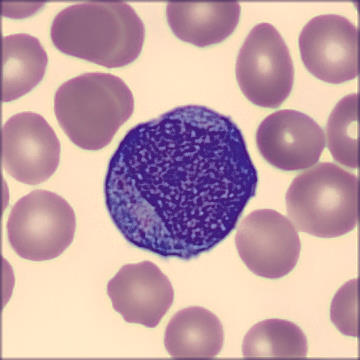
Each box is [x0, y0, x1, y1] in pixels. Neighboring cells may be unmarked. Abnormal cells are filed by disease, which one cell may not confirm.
Microscope photo of a blood film.
[102, 103, 258, 261]: acute promyelocytic leukemia (AML-M3) cell